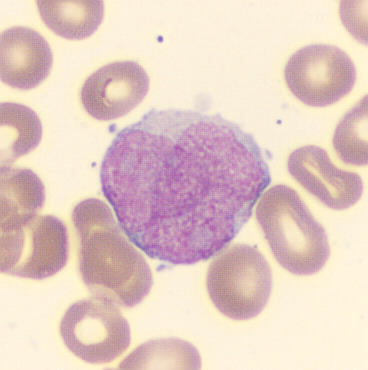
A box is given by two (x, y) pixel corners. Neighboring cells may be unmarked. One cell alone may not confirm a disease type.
Peripheral blood smear.
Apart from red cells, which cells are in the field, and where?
Acute promyelocytic leukemia (AML-M3) cell: (98, 105)-(273, 268)